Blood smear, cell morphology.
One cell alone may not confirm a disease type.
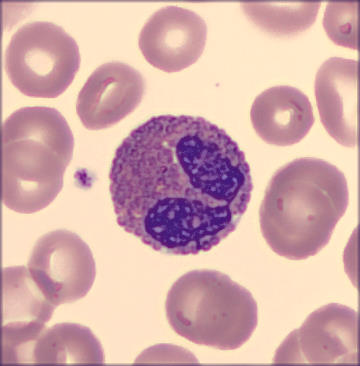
Classified as an eosinophil.